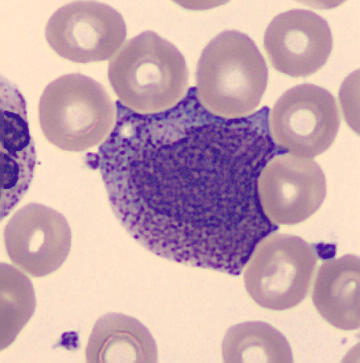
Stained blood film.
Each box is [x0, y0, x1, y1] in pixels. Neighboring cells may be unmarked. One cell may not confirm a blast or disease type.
Promyelocyte: [100, 88, 277, 275]